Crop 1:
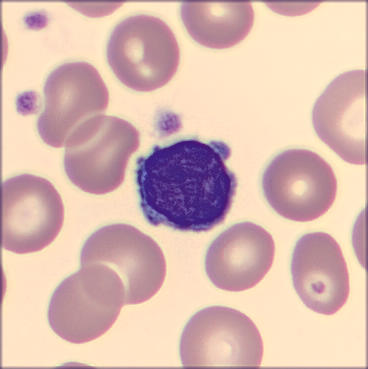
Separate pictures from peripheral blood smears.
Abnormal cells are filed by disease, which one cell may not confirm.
Lymphocyte.
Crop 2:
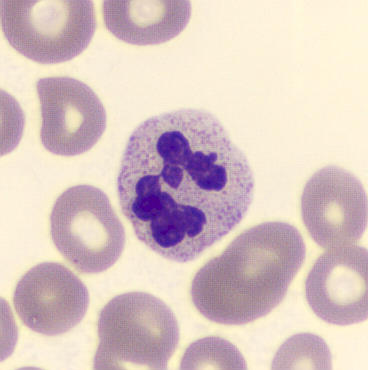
Neutrophil.
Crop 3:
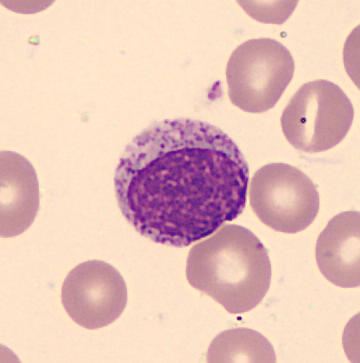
Myelocyte.
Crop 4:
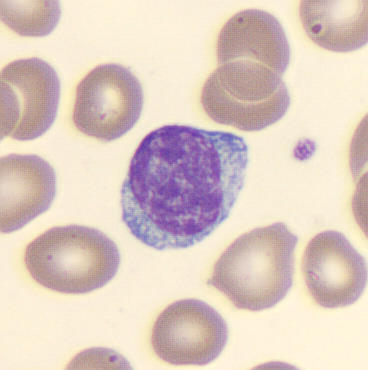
Chronic lymphocytic leukemia cell.